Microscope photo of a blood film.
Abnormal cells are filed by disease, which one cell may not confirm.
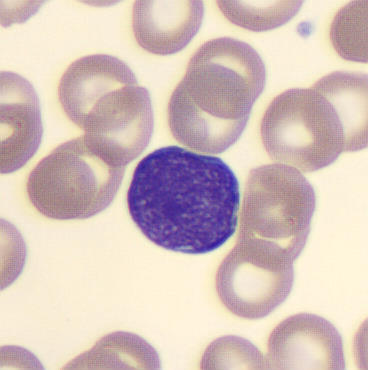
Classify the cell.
Lymphoblast.